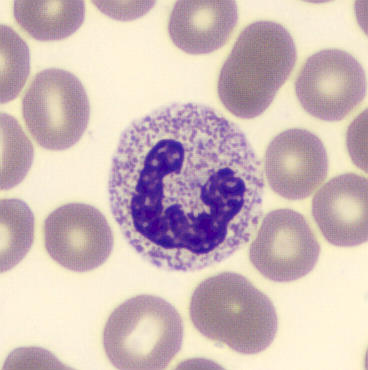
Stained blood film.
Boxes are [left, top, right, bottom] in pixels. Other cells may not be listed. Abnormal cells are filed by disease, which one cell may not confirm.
Neutrophil: [103, 99, 264, 276]